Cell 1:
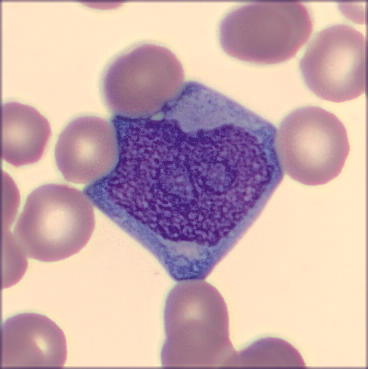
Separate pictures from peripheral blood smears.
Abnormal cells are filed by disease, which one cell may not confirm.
Lymphoblast.
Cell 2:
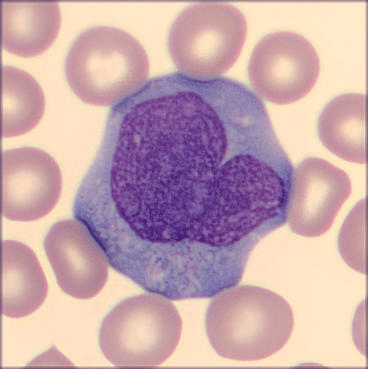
Hyperbasophilic/activated lymphocyte.
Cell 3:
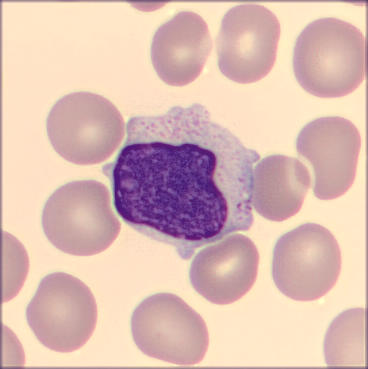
Large granular lymphocyte.
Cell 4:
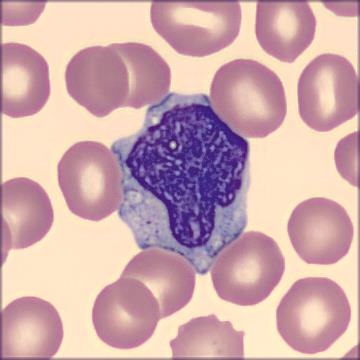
Monocyte.
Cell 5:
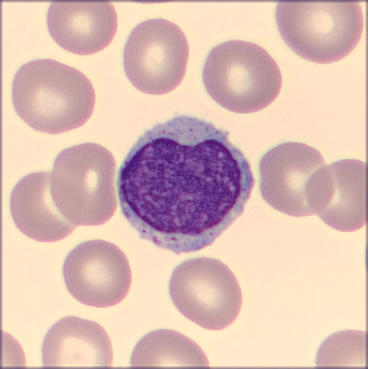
Large granular lymphocyte.
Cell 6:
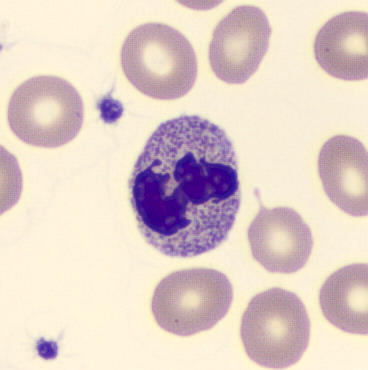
Neutrophil.